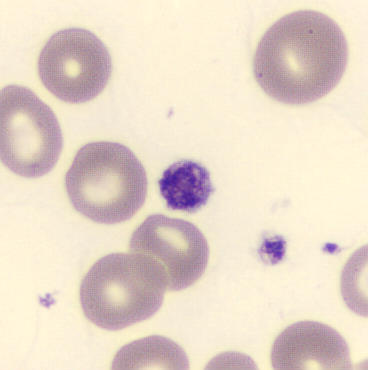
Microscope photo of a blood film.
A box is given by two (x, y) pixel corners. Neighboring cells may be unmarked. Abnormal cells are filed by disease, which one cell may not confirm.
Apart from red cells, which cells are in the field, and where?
Giant platelet: (141, 149)-(206, 214)